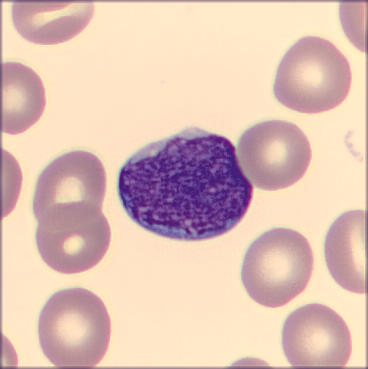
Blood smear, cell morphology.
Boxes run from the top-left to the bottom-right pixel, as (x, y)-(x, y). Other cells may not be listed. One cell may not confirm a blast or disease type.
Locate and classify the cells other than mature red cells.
Lymphoblast: (116, 124)-(252, 244)